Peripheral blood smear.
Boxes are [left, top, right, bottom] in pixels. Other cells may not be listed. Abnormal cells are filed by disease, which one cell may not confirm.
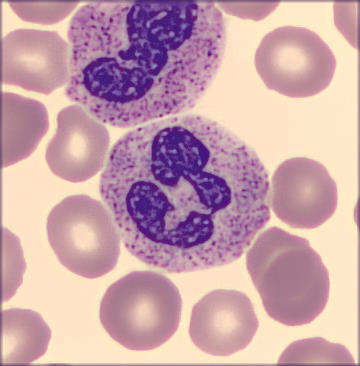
Neutrophil: [97, 114, 271, 274]